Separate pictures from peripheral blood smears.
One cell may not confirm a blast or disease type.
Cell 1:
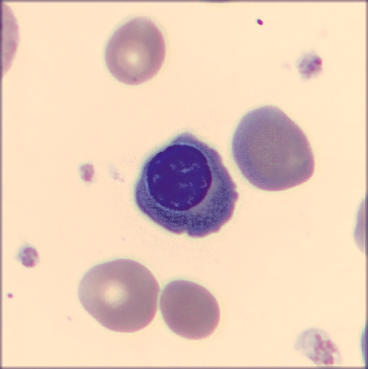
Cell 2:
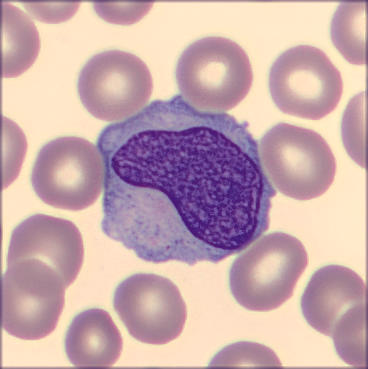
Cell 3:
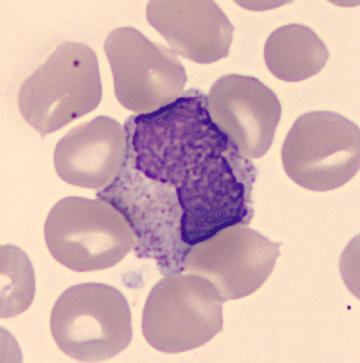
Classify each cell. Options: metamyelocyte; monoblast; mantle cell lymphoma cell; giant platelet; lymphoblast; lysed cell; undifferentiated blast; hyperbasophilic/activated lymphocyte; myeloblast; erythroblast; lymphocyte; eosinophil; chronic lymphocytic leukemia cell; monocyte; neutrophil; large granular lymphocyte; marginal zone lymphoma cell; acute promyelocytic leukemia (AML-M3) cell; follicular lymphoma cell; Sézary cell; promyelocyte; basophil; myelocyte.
Cell 1: erythroblast
Cell 2: hyperbasophilic/activated lymphocyte
Cell 3: metamyelocyte